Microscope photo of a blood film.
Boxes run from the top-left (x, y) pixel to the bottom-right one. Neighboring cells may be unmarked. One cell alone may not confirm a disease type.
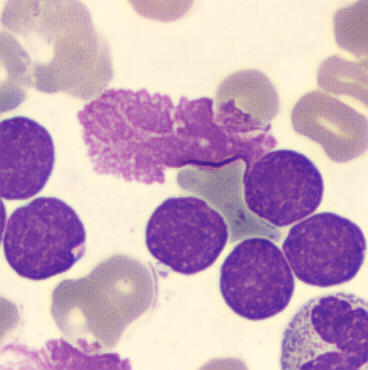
Follicular lymphoma cell: (2, 194) to (87, 281)
Follicular lymphoma cell: (134, 191) to (218, 274)
Follicular lymphoma cell: (207, 218) to (324, 318)
Follicular lymphoma cell: (237, 135) to (318, 224)
4 cells are marked: follicular lymphoma cell (4).